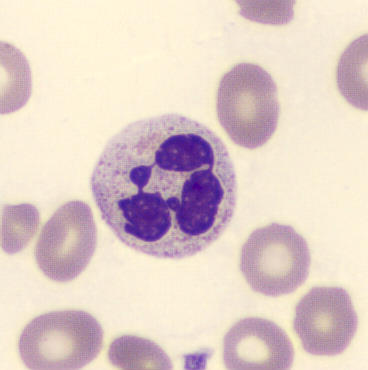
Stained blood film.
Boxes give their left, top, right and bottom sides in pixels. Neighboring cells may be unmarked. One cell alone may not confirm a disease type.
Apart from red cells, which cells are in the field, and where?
Neutrophil: left=88, top=110, right=238, bottom=262